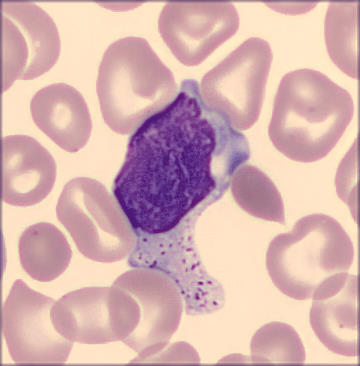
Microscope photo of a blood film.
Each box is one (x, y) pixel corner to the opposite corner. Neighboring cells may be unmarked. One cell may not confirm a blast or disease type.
Large granular lymphocyte: (113, 84) to (249, 278)